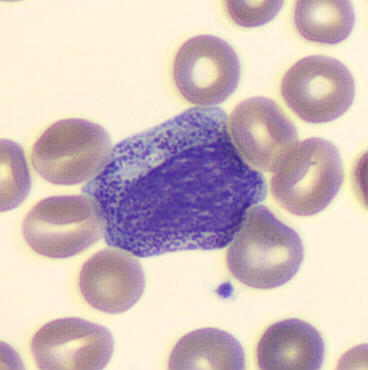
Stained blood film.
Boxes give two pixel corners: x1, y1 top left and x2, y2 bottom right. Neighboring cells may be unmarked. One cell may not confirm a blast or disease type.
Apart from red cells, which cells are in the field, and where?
Promyelocyte: x1=84 y1=102 x2=268 y2=260